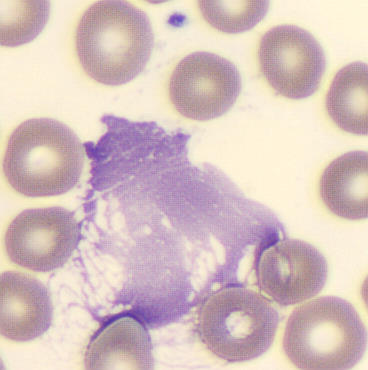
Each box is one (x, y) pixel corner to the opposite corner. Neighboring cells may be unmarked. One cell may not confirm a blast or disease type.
Blood smear, cell morphology.
Lysed cell: (69, 115) to (249, 328)